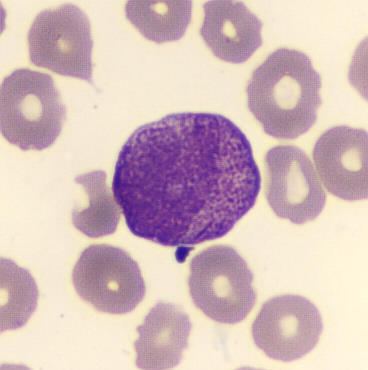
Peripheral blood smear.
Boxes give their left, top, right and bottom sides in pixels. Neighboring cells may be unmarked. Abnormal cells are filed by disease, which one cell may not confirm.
left=112, top=106, right=263, bottom=248: acute promyelocytic leukemia (AML-M3) cell